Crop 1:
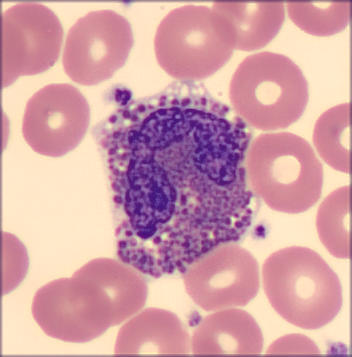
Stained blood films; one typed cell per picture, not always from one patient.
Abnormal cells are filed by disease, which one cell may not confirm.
Eosinophil.
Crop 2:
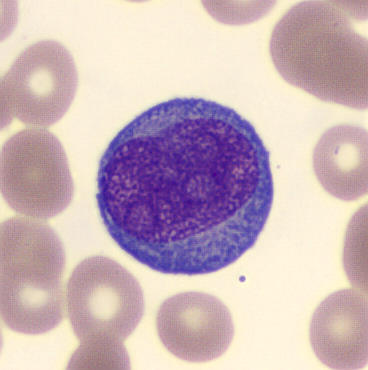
Monoblast.
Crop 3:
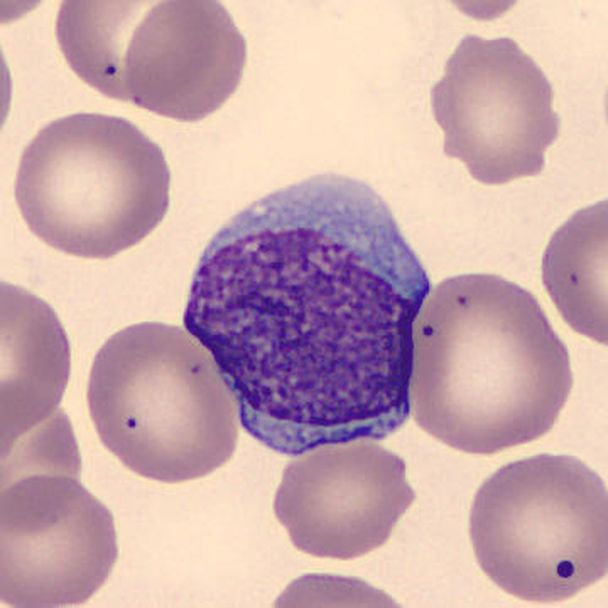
Myeloblast.
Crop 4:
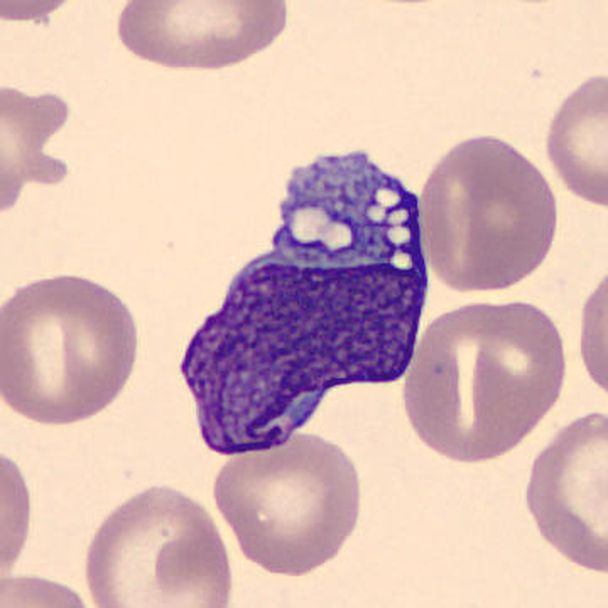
Monocyte.
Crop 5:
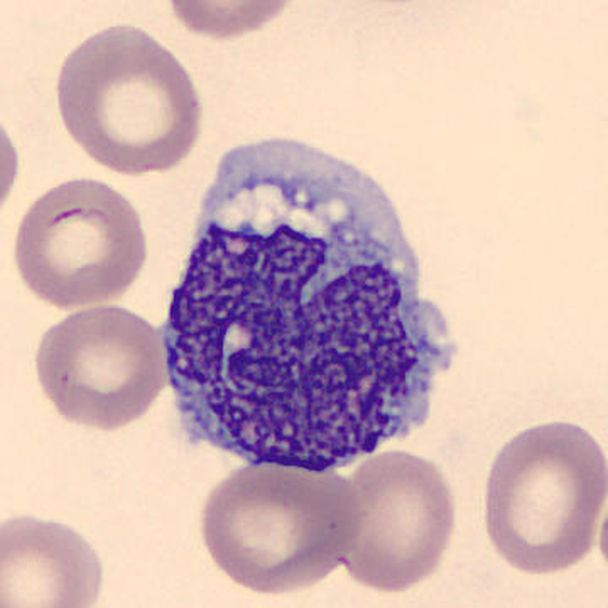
Monocyte.
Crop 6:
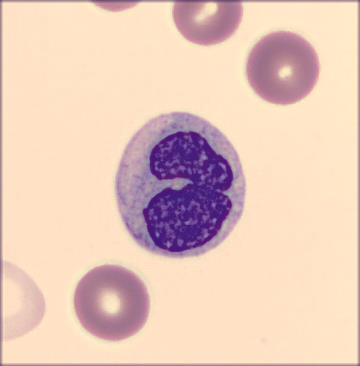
Monocyte.